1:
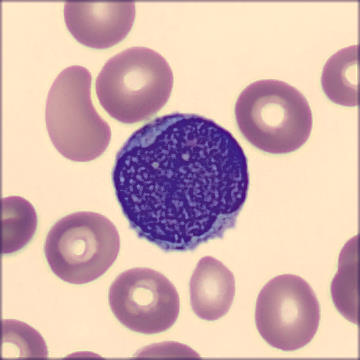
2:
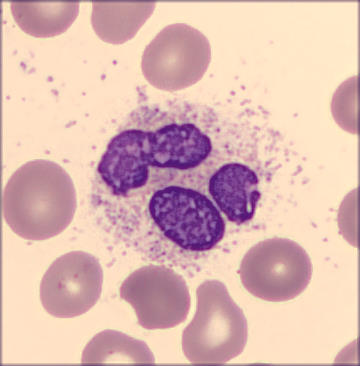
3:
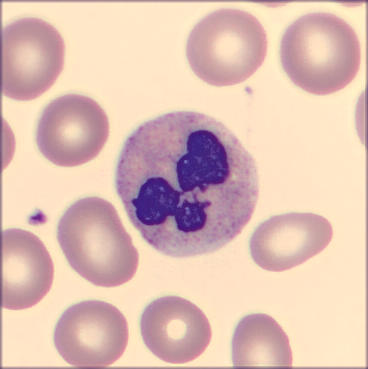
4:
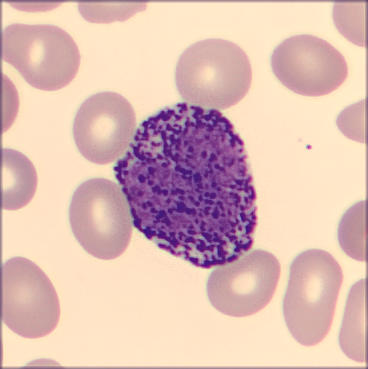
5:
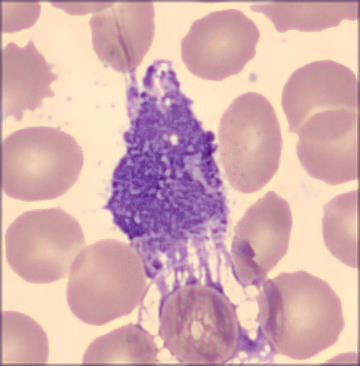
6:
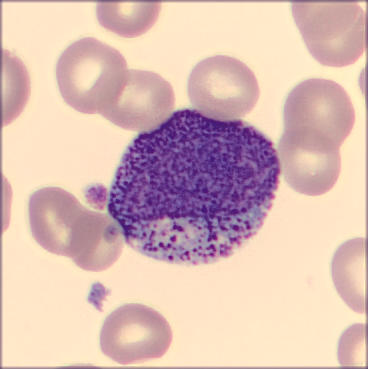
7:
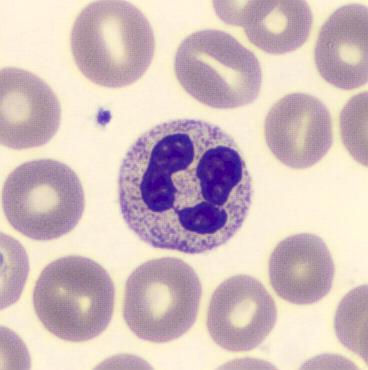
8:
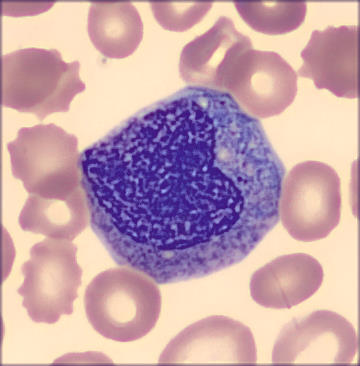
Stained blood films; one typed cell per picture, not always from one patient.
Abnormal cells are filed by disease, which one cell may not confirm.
1: acute promyelocytic leukemia (AML-M3) cell
2: lysed cell
3: neutrophil
4: basophil
5: lysed cell
6: myelocyte
7: neutrophil
8: promyelocyte